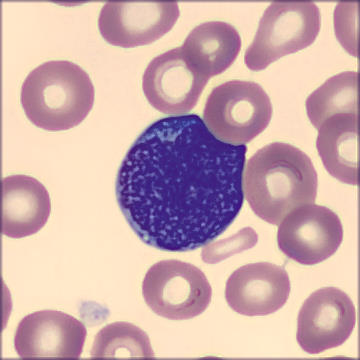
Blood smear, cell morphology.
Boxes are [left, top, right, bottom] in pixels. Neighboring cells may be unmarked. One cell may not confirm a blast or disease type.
Undifferentiated blast: [112, 113, 248, 254]